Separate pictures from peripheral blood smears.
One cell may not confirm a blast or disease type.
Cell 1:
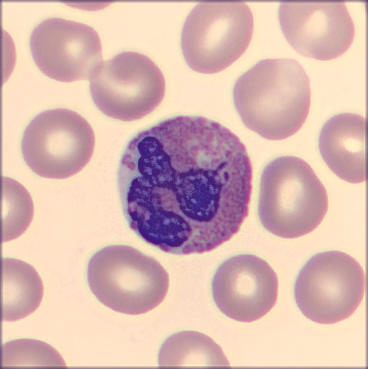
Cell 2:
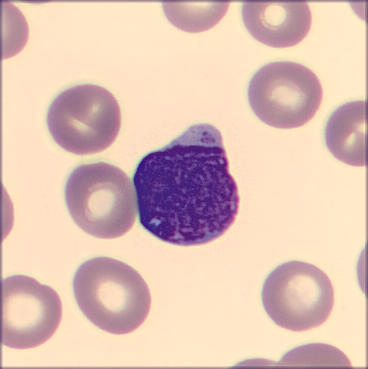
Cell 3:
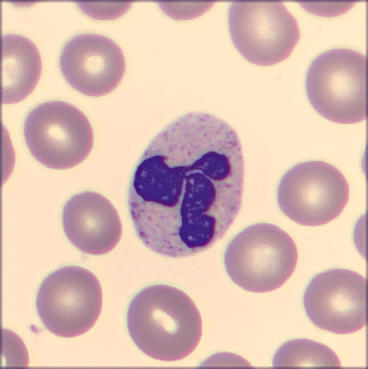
Cell 1: eosinophil
Cell 2: lymphoblast
Cell 3: neutrophil